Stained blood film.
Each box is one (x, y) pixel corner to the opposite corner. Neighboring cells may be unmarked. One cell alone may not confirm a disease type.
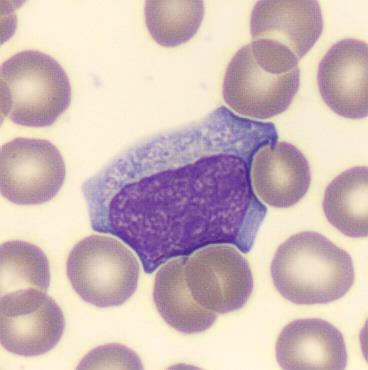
Hyperbasophilic/activated lymphocyte: (81, 104) to (280, 278)